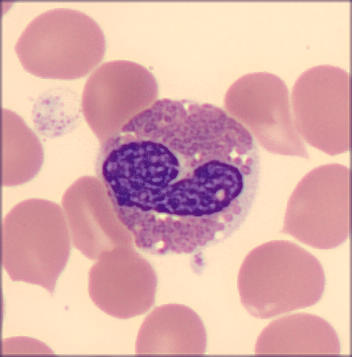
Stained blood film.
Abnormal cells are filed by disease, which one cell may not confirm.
Cell type: eosinophil.